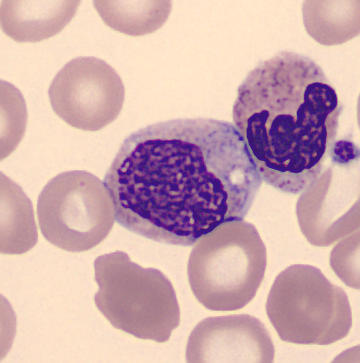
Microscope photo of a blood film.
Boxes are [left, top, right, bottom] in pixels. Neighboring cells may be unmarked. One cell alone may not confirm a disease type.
Metamyelocyte: [103, 115, 259, 246]